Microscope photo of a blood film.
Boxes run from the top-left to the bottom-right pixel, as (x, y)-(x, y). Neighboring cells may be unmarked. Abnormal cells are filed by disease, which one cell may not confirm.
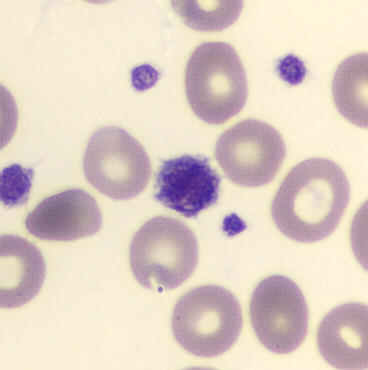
(154, 154)-(220, 217): giant platelet